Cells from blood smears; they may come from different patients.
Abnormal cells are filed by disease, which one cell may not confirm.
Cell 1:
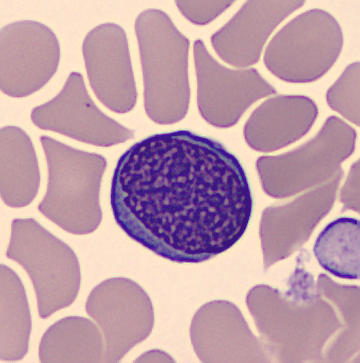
Myeloblast.
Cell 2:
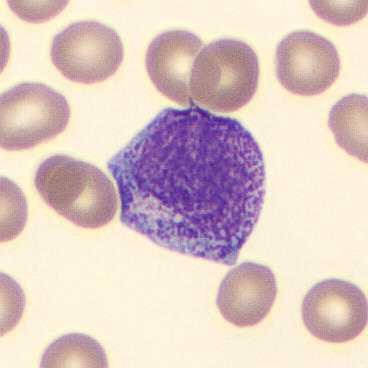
Promyelocyte.